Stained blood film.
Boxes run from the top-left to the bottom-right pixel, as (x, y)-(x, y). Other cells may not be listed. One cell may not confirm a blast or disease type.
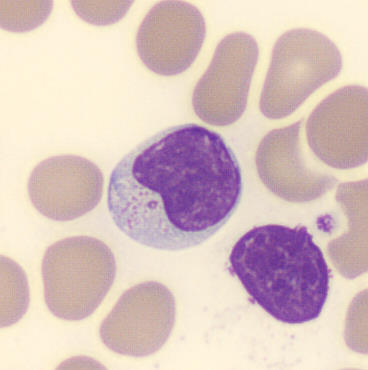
(104, 120)-(245, 256): large granular lymphocyte
(227, 220)-(333, 325): large granular lymphocyte